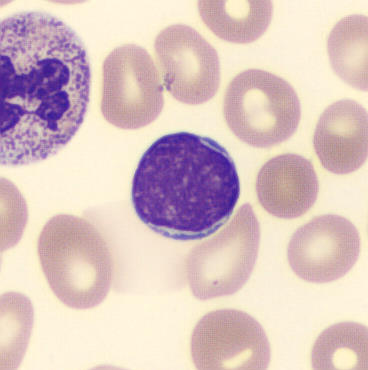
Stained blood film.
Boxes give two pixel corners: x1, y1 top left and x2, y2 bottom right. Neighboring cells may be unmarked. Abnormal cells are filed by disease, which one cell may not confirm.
Lymphocyte: x1=128 y1=128 x2=242 y2=241